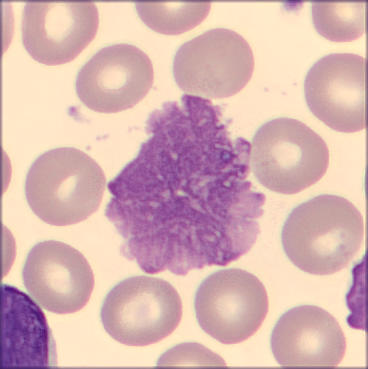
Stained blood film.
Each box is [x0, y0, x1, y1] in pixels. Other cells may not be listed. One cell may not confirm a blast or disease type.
Lysed cell: [103, 97, 263, 276]